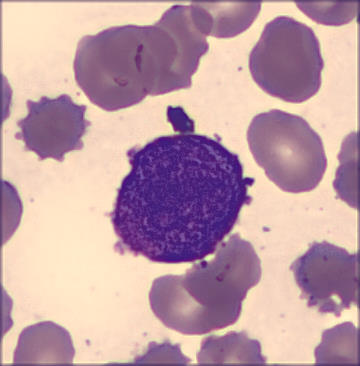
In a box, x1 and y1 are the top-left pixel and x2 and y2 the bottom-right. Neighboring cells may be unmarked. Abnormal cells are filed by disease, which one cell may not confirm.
Peripheral blood smear.
Acute promyelocytic leukemia (AML-M3) cell: x1=109 y1=133 x2=251 y2=265